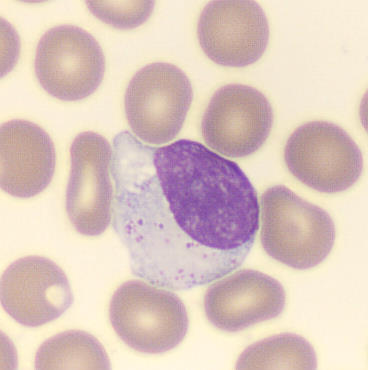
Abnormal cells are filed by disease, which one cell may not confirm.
Blood smear, cell morphology.
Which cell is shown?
This is a large granular lymphocyte.